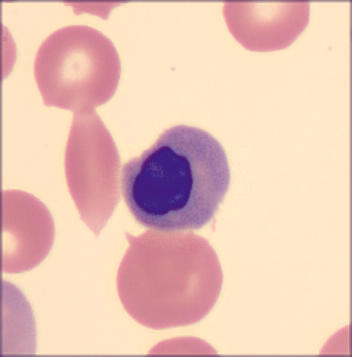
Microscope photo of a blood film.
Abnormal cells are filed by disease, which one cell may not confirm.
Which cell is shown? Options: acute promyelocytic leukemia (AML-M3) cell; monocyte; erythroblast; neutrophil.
Erythroblast.